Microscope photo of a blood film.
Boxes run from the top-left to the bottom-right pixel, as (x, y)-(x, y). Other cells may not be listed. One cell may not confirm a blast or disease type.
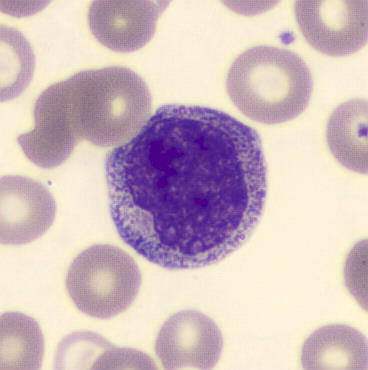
(102, 101)-(271, 273): promyelocyte